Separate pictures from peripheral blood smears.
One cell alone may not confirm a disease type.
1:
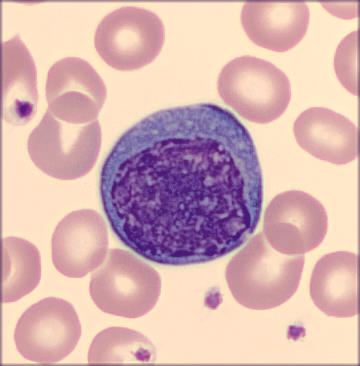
Hyperbasophilic/activated lymphocyte.
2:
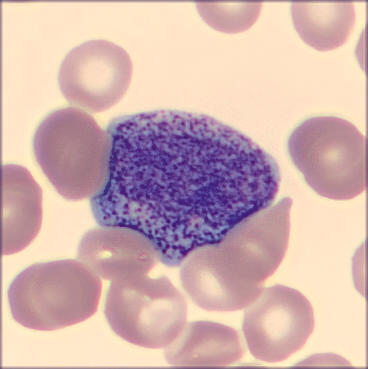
Myelocyte.
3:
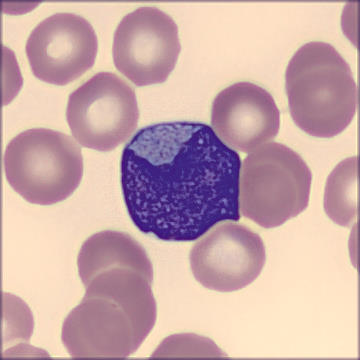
Myeloblast.